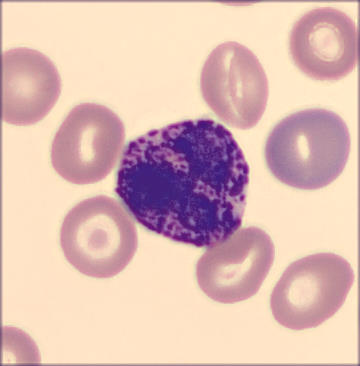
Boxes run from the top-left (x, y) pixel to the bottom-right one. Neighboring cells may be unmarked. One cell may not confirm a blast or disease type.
Peripheral blood smear.
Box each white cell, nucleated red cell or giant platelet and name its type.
Basophil: (114, 115) to (252, 249)